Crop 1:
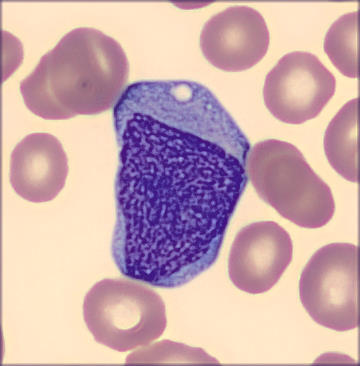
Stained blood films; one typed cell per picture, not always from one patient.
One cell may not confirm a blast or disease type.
Myeloblast.
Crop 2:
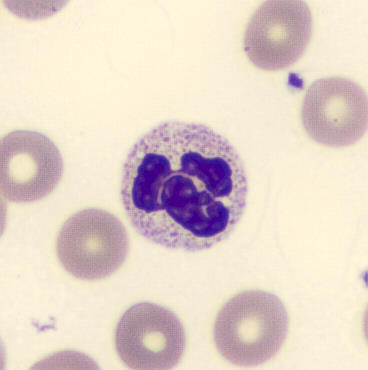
Neutrophil.